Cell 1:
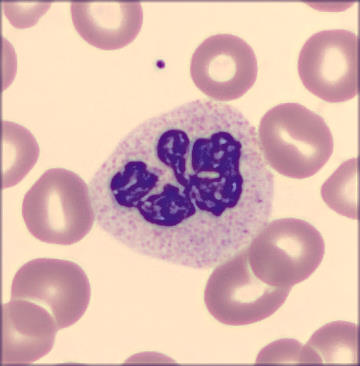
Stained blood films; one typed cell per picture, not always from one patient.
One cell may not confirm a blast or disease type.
Neutrophil.
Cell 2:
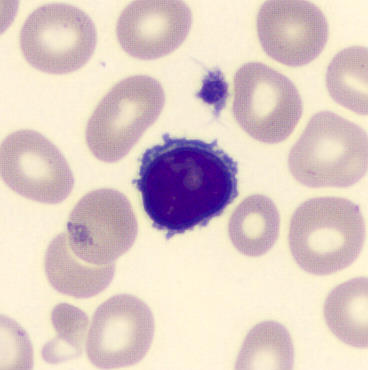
Lymphocyte.
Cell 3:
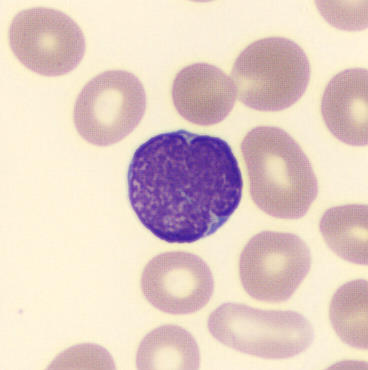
Mantle cell lymphoma cell.